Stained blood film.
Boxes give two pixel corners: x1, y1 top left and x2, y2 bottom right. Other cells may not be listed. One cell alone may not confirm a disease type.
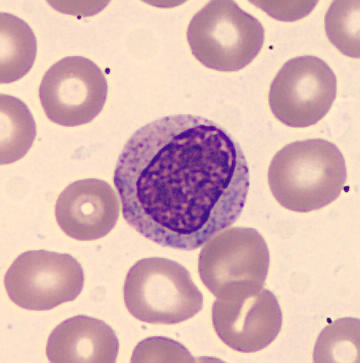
Myelocyte: x1=112 y1=112 x2=251 y2=253